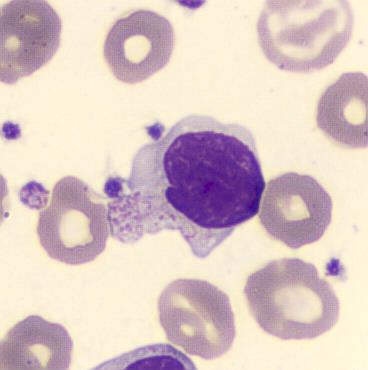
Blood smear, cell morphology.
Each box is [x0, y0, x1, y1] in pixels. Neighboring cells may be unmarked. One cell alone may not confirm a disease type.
[83, 113, 242, 260]: large granular lymphocyte